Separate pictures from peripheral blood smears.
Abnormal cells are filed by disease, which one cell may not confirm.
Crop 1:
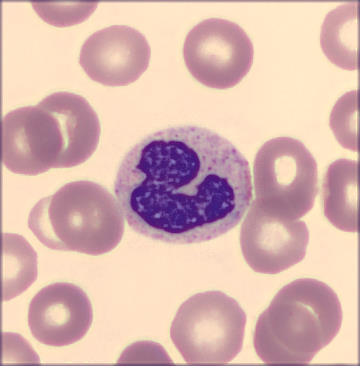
Neutrophil.
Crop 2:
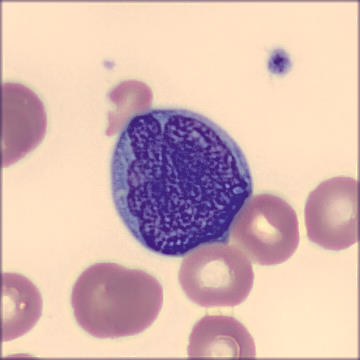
Undifferentiated blast.
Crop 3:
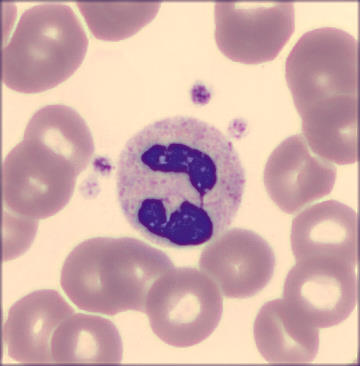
Neutrophil.
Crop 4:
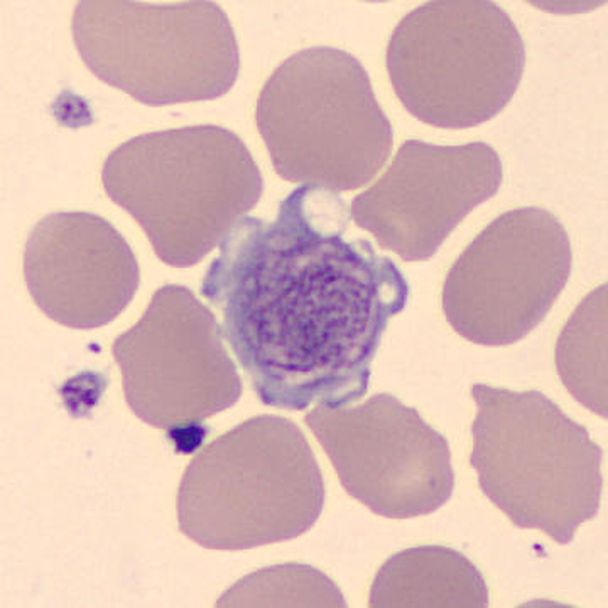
Giant platelet.
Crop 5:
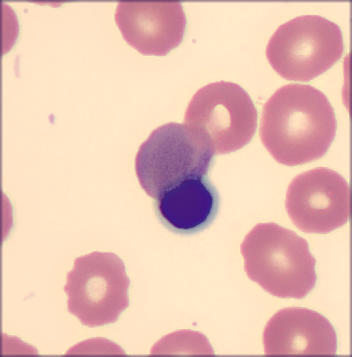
Erythroblast.
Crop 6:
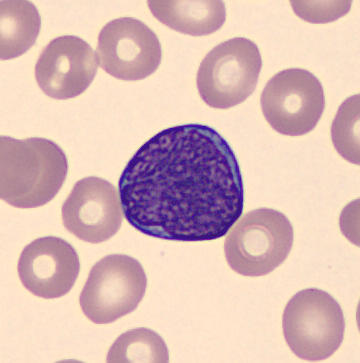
Lymphoblast.